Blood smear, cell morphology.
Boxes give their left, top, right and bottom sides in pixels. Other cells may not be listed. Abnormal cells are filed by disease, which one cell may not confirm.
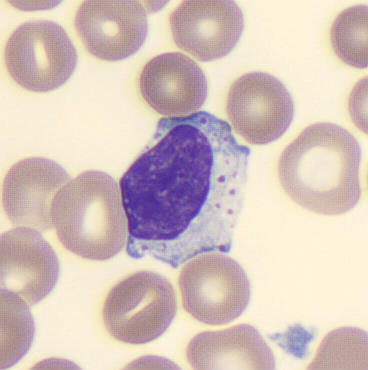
left=115, top=106, right=252, bottom=269: large granular lymphocyte